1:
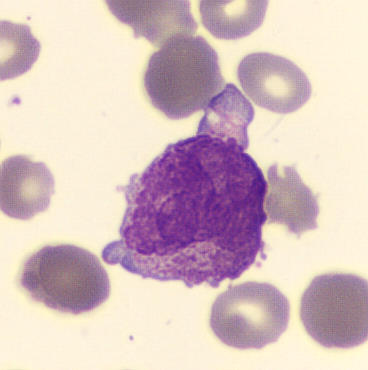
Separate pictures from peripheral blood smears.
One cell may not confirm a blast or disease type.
Acute promyelocytic leukemia (AML-M3) cell.
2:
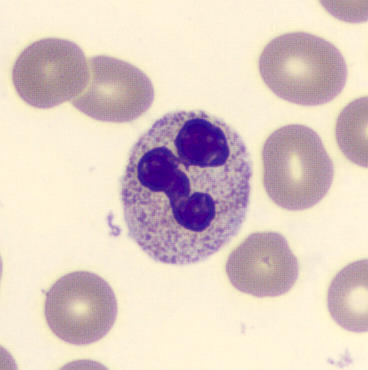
Neutrophil.